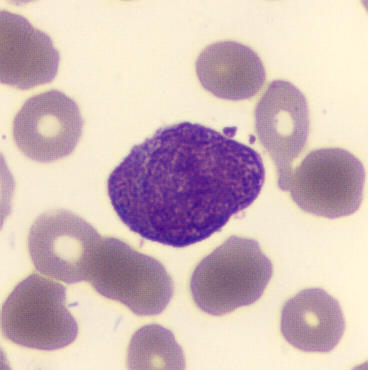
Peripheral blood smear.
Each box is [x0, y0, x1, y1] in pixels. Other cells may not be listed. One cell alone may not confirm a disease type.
Acute promyelocytic leukemia (AML-M3) cell: [106, 119, 266, 248]